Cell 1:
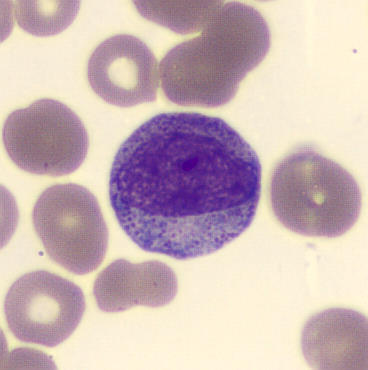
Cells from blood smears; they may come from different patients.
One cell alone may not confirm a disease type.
Promyelocyte.
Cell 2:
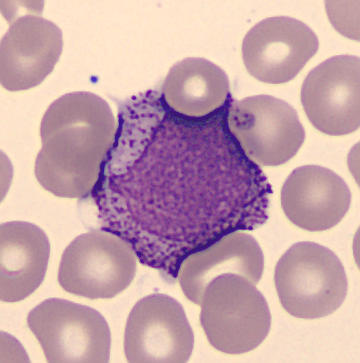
Promyelocyte.
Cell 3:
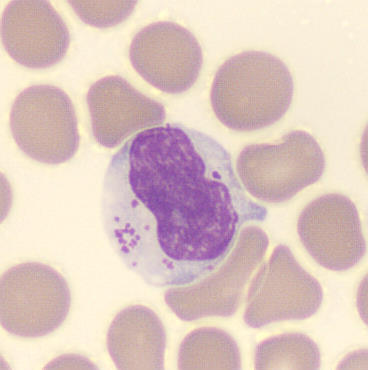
Large granular lymphocyte.
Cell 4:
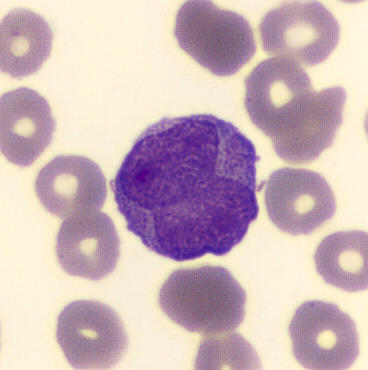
Acute promyelocytic leukemia (AML-M3) cell.